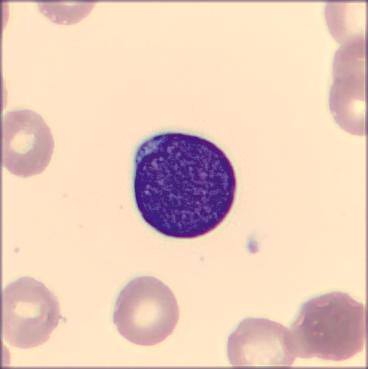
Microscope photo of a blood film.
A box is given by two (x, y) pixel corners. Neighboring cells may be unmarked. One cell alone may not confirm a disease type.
Lymphoblast: (129, 127)-(237, 240)